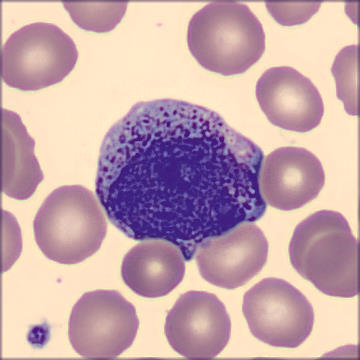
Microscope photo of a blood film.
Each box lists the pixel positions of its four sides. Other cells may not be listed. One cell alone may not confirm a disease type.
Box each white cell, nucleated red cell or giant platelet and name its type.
Acute promyelocytic leukemia (AML-M3) cell: left=93, top=95, right=268, bottom=260